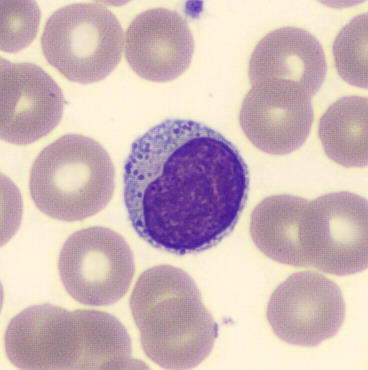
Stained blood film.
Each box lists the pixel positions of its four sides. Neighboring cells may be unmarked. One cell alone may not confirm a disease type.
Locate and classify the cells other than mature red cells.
Large granular lymphocyte: left=121, top=117, right=252, bottom=259